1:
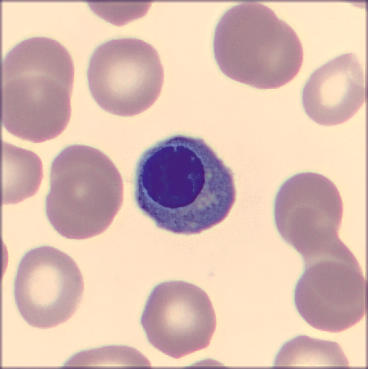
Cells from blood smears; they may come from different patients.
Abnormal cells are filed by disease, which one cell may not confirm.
Erythroblast.
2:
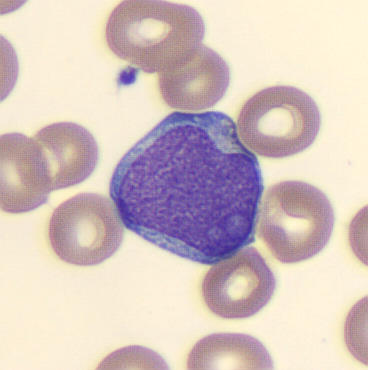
Myeloblast.